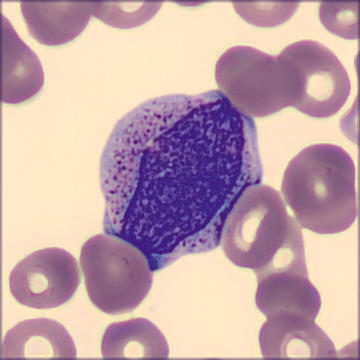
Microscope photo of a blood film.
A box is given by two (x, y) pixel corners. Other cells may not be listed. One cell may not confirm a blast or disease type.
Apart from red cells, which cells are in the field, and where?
Acute promyelocytic leukemia (AML-M3) cell: (96, 88)-(262, 269)